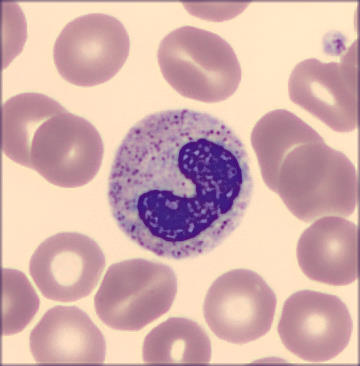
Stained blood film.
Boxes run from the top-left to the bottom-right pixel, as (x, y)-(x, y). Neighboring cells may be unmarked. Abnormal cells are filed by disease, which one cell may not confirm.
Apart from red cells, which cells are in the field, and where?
Metamyelocyte: (105, 106)-(252, 259)